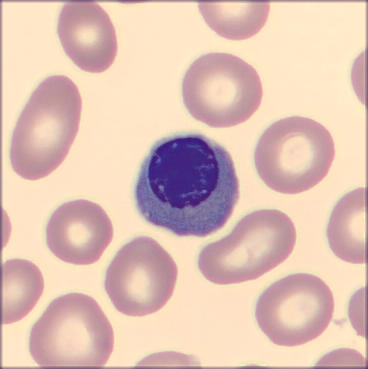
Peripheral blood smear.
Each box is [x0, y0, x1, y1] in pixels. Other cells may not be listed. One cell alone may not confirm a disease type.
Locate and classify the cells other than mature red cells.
Erythroblast: [132, 129, 240, 238]